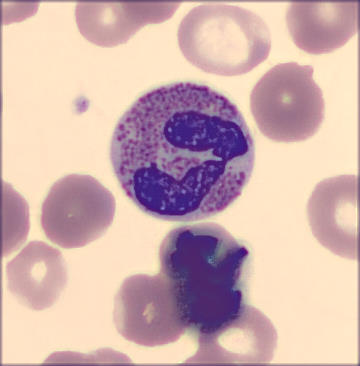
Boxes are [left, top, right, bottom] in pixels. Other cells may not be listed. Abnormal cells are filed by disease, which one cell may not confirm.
Microscope photo of a blood film.
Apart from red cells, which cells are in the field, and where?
Eosinophil: [107, 79, 257, 224]
Eosinophil: [159, 222, 251, 336]